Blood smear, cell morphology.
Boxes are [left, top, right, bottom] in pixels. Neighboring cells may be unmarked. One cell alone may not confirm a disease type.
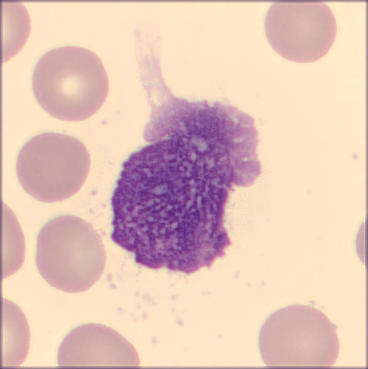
Lysed cell: [107, 99, 259, 275]